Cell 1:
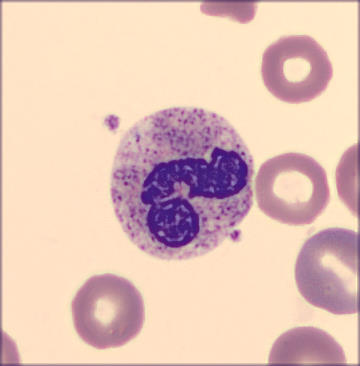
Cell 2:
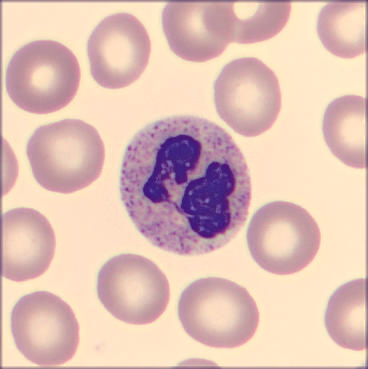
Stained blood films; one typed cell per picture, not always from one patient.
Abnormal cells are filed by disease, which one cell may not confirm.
Cell 1: neutrophil
Cell 2: neutrophil